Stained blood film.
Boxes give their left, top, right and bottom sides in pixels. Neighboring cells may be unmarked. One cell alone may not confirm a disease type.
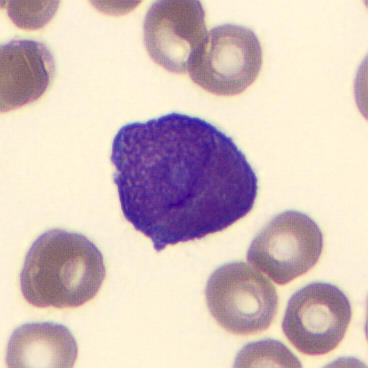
Acute promyelocytic leukemia (AML-M3) cell: left=106, top=106, right=262, bottom=249